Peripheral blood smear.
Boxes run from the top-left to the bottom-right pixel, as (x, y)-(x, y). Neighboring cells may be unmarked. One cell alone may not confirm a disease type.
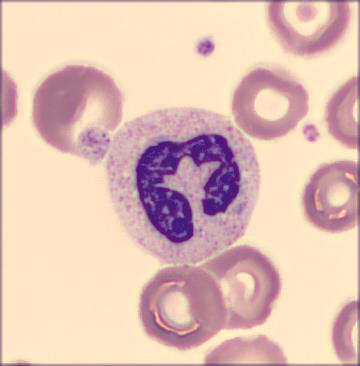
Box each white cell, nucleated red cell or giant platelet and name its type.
Neutrophil: (104, 105)-(261, 267)